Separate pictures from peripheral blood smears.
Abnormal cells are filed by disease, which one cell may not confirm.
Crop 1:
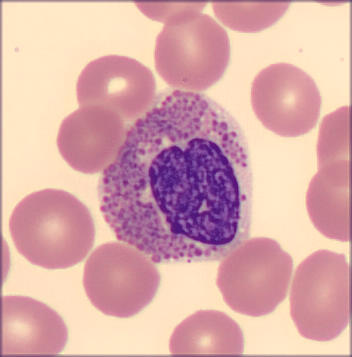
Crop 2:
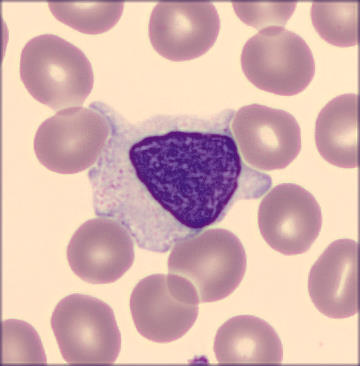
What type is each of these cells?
Crop 1: eosinophil
Crop 2: large granular lymphocyte